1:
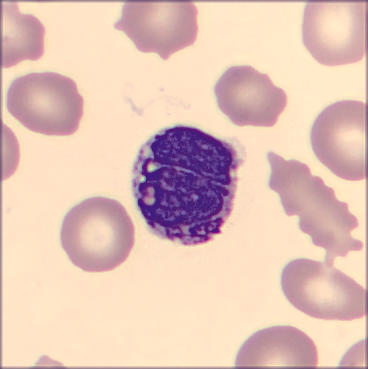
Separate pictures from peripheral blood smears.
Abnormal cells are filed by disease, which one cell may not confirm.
Basophil.
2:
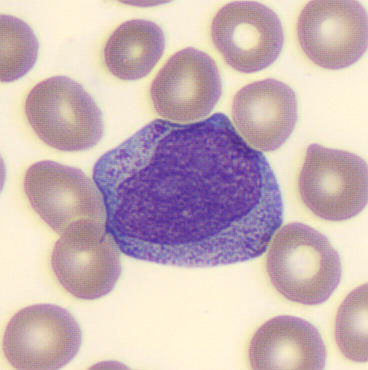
Myeloblast.